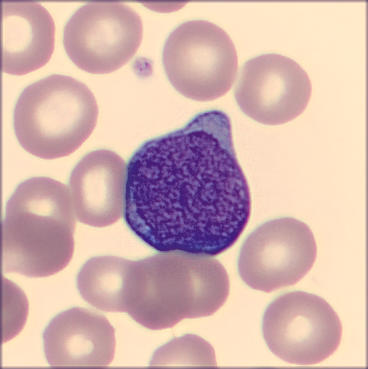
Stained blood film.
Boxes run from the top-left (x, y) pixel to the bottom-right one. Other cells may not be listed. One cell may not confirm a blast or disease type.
Undifferentiated blast: (122, 107) to (253, 257)